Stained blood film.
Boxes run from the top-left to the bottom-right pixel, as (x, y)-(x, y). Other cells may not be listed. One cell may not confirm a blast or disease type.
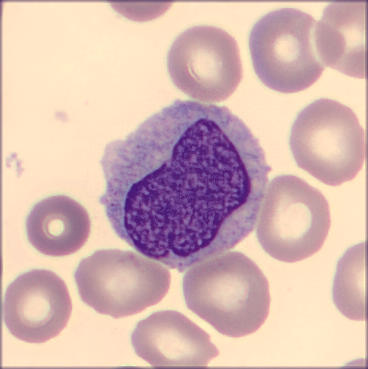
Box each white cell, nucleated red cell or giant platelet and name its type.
Monocyte: (99, 99)-(270, 272)